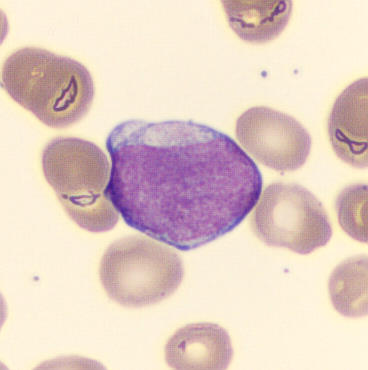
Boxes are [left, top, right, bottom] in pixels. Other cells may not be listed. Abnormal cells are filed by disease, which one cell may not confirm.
Microscope photo of a blood film.
Acute promyelocytic leukemia (AML-M3) cell: [100, 112, 264, 252]